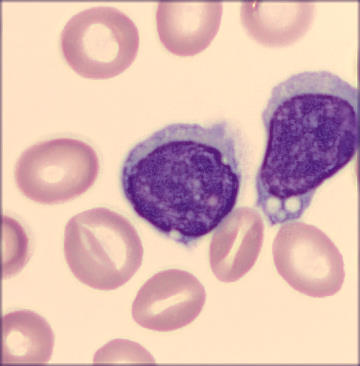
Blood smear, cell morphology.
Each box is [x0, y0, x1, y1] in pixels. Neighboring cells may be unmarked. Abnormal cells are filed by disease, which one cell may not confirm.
Chronic lymphocytic leukemia cell: [118, 119, 244, 246]
Chronic lymphocytic leukemia cell: [255, 67, 357, 224]